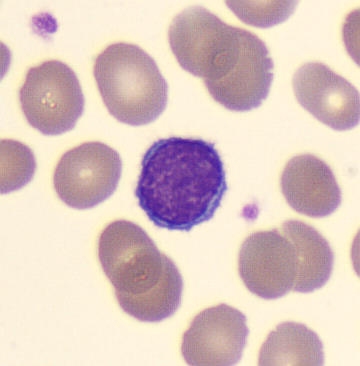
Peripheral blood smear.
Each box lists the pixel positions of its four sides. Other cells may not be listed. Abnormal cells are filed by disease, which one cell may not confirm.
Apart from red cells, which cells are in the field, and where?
Lymphocyte: left=132, top=133, right=228, bottom=233